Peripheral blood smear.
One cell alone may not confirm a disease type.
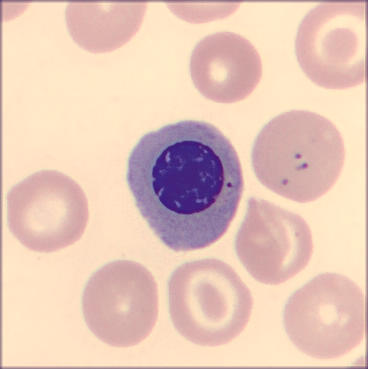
Cell type: erythroblast.